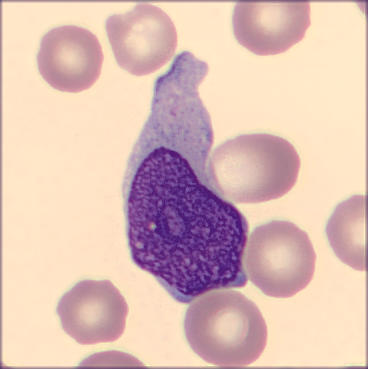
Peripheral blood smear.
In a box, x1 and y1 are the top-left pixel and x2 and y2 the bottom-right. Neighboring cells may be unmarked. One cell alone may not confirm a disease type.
x1=120 y1=48 x2=248 y2=311: myeloblast